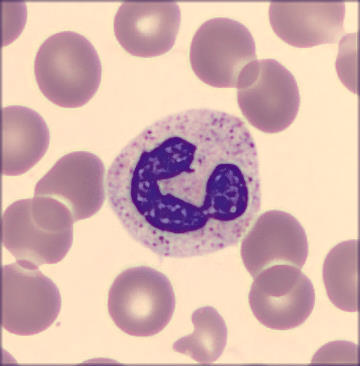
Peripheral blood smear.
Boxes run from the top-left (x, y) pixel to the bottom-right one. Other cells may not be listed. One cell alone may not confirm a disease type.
(105, 107) to (261, 259): neutrophil